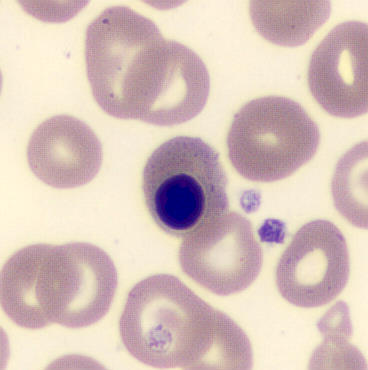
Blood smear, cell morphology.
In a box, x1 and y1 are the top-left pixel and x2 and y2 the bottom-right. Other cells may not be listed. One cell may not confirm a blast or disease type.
x1=141 y1=135 x2=229 y2=243: erythroblast